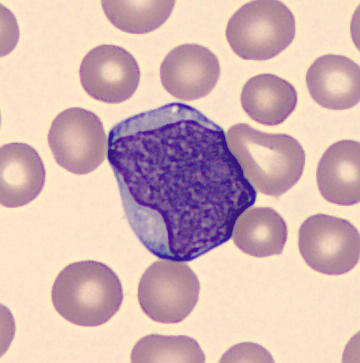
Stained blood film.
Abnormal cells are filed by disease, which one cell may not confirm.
Cell type: lymphoblast.